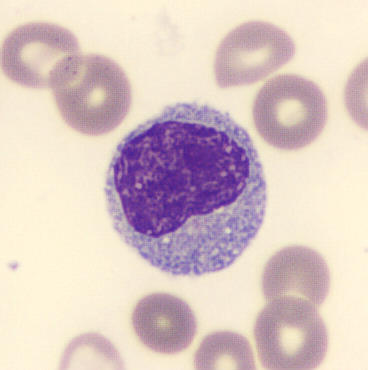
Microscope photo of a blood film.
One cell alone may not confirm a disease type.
This is a monocyte.